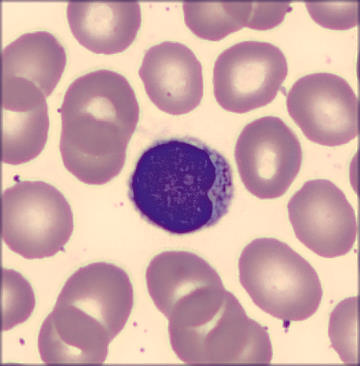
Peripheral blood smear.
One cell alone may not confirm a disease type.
Large granular lymphocyte.